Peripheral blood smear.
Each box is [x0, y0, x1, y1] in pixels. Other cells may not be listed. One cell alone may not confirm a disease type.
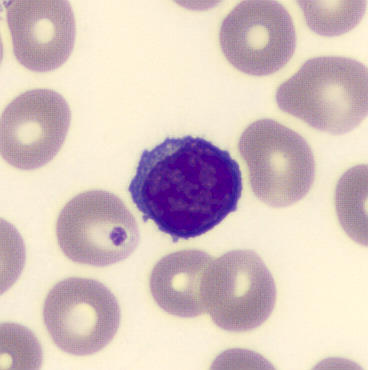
Lymphocyte: [128, 132, 243, 241]